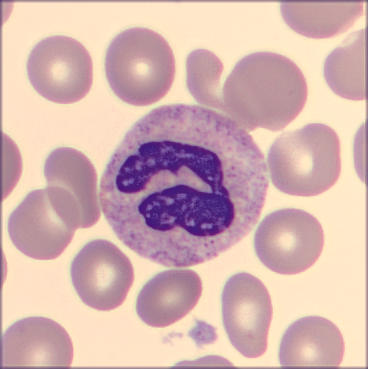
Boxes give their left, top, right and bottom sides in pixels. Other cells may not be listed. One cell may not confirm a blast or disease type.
Microscope photo of a blood film.
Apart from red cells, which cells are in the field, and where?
Neutrophil: left=98, top=103, right=267, bottom=270